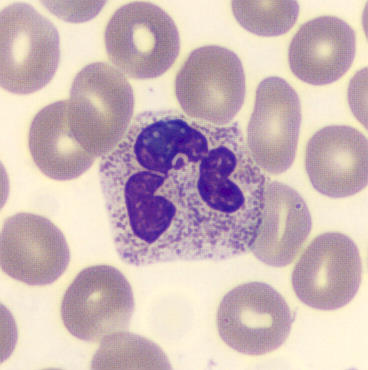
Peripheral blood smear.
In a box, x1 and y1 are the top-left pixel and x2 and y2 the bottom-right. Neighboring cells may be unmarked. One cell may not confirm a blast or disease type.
Neutrophil: x1=96 y1=107 x2=266 y2=268